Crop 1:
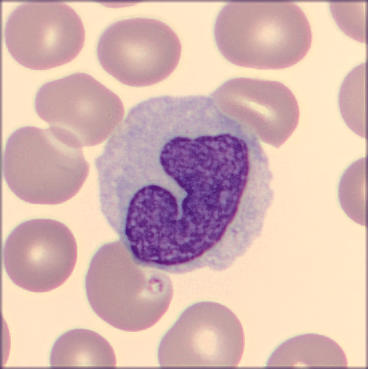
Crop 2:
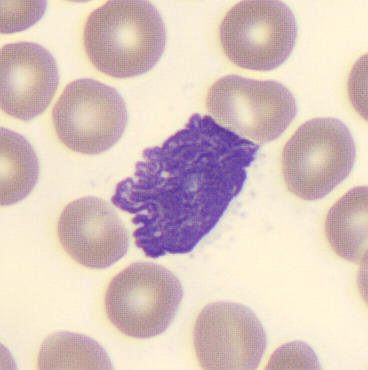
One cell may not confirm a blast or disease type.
Cells from blood smears; they may come from different patients.
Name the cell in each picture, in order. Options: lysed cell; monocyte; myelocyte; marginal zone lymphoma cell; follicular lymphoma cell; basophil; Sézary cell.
Crop 1: monocyte
Crop 2: lysed cell